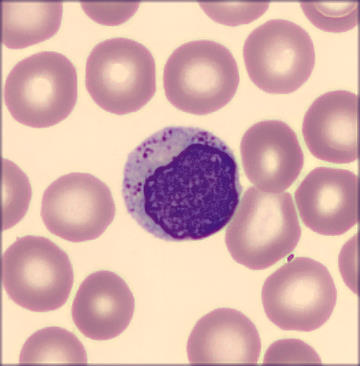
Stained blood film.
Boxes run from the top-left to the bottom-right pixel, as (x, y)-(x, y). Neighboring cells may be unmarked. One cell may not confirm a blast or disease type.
(121, 124)-(241, 242): large granular lymphocyte